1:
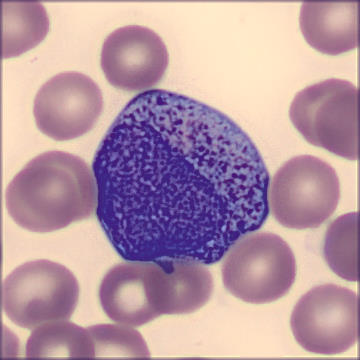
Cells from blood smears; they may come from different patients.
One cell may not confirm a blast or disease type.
Acute promyelocytic leukemia (AML-M3) cell.
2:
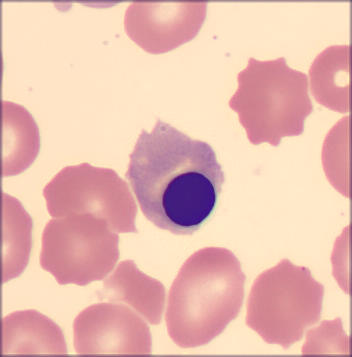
Erythroblast.